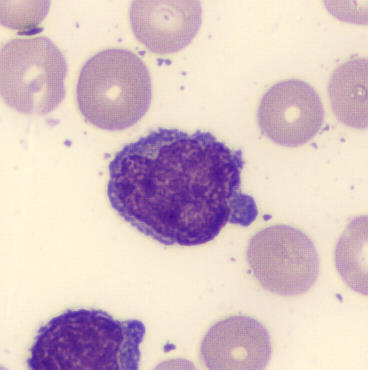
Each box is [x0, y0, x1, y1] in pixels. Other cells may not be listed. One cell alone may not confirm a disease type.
Peripheral blood smear.
Lymphoblast: [104, 122, 250, 250]